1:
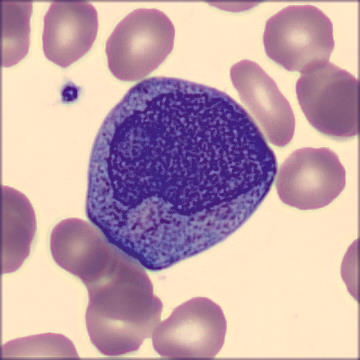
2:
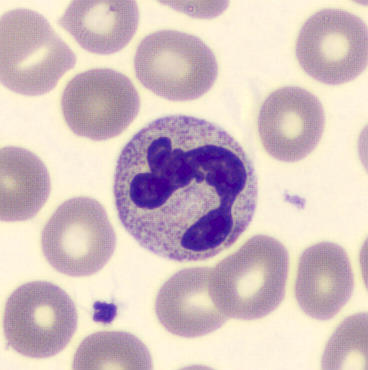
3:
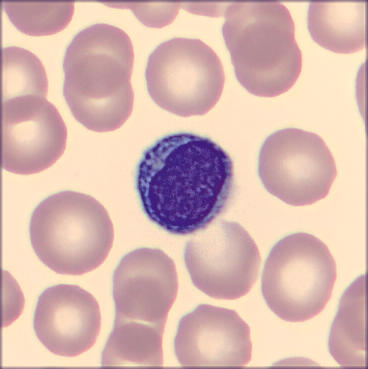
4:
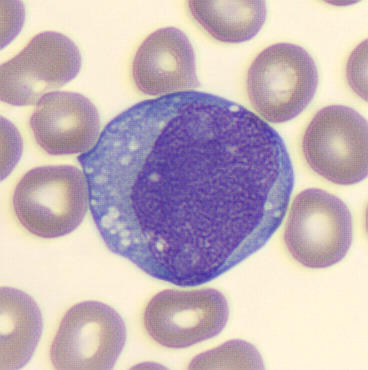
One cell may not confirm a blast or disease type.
Separate pictures from peripheral blood smears.
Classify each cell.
1: acute promyelocytic leukemia (AML-M3) cell
2: neutrophil
3: lymphocyte
4: monoblast